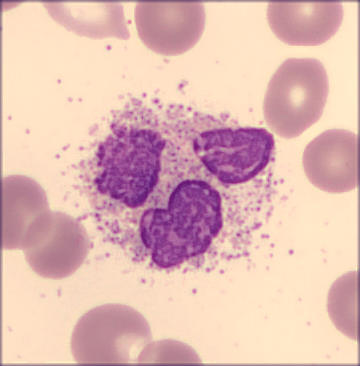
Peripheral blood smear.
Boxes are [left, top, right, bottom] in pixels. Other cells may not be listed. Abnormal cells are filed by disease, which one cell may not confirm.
[84, 101, 271, 275]: lysed cell